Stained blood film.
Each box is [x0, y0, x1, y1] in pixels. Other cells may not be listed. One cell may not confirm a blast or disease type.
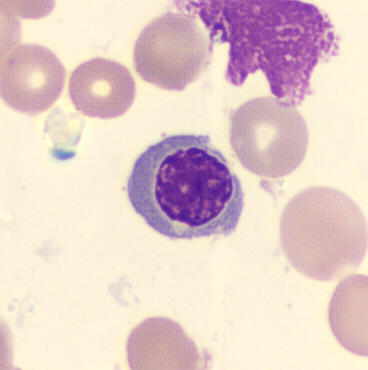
Erythroblast: [126, 132, 244, 242]
Lysed cell: [188, 0, 331, 109]